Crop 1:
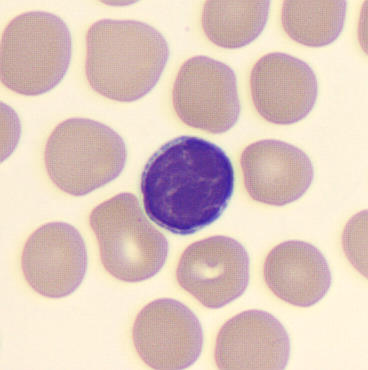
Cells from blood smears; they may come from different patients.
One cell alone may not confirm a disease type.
Chronic lymphocytic leukemia cell.
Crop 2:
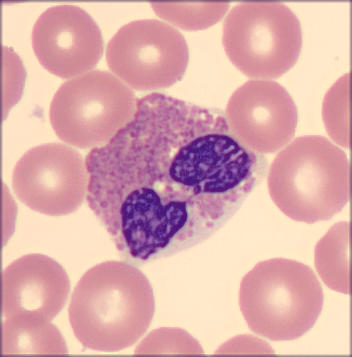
Eosinophil.
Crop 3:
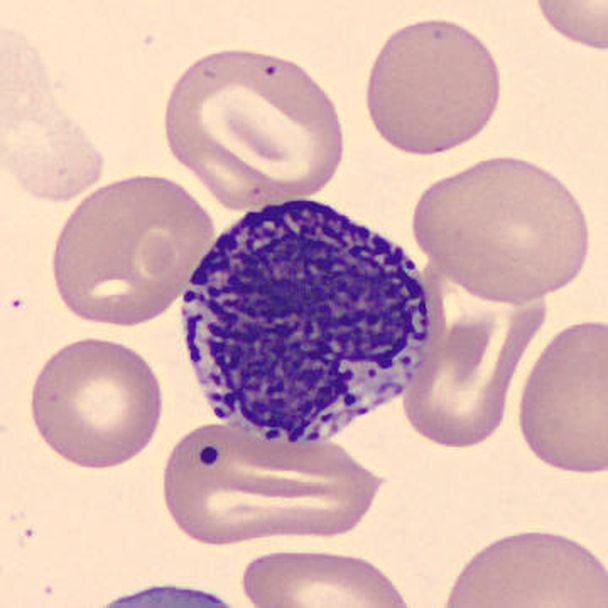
Basophil.
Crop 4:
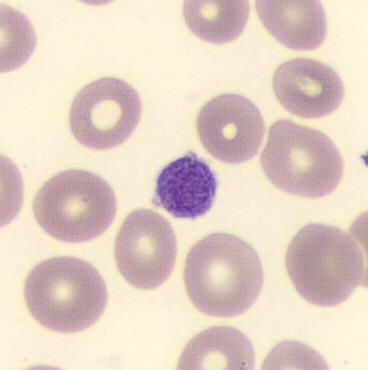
Giant platelet.
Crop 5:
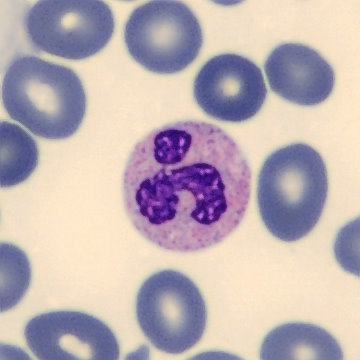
Neutrophil.
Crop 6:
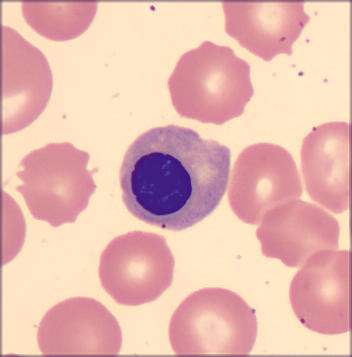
Erythroblast.